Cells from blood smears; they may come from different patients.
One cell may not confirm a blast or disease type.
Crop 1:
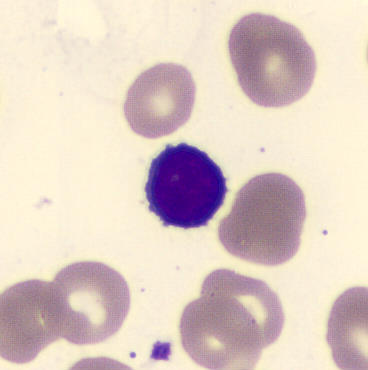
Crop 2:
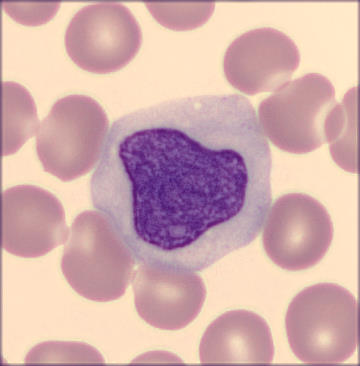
Crop 1: lymphocyte
Crop 2: monocyte